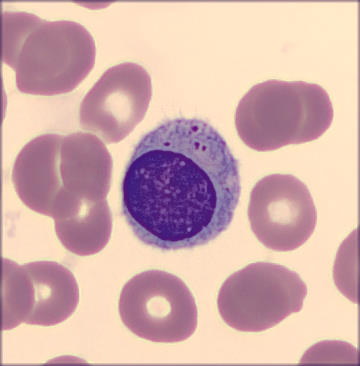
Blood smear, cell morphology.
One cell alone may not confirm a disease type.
The cell is a large granular lymphocyte.